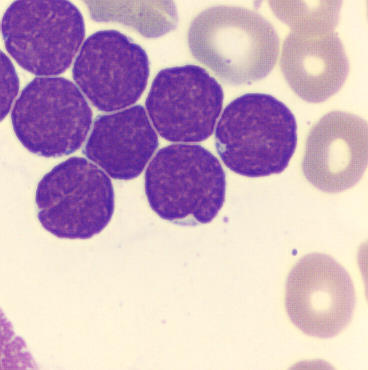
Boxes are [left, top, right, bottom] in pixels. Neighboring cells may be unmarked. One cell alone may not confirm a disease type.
Blood smear, cell morphology.
8 cells are marked: follicular lymphoma cell (8).
[0, 0, 74, 67]: follicular lymphoma cell
[18, 63, 88, 142]: follicular lymphoma cell
[18, 151, 127, 238]: follicular lymphoma cell
[71, 19, 141, 106]: follicular lymphoma cell
[85, 101, 158, 180]: follicular lymphoma cell
[141, 142, 229, 228]: follicular lymphoma cell
[146, 62, 223, 143]: follicular lymphoma cell
[214, 83, 296, 182]: follicular lymphoma cell